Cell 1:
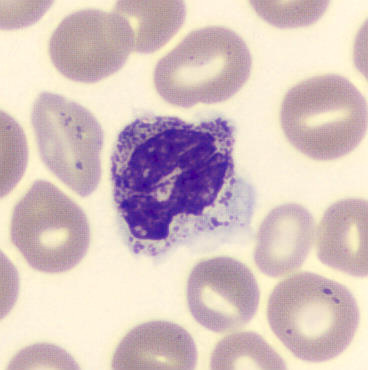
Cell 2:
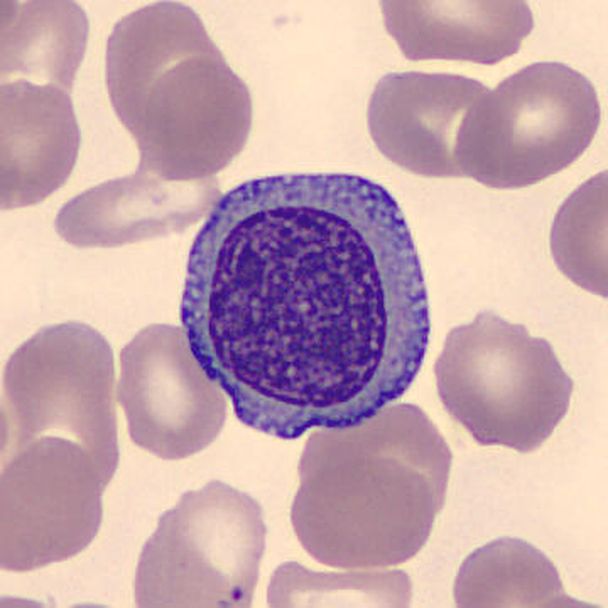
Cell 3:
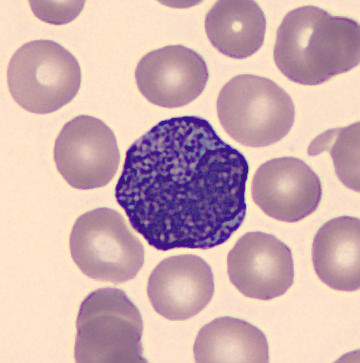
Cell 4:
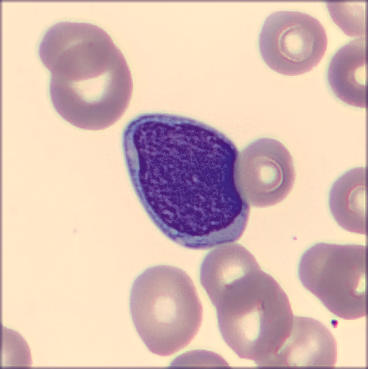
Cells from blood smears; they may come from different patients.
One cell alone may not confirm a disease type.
Cell 1: neutrophil
Cell 2: monoblast
Cell 3: promyelocyte
Cell 4: lymphocyte